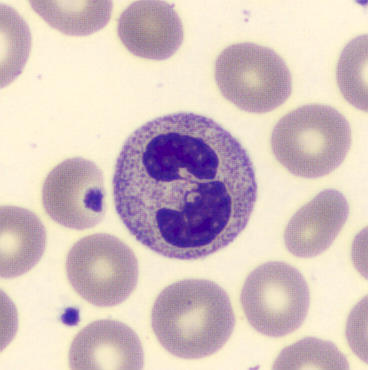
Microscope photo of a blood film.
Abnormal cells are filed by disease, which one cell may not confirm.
Classified as a neutrophil.